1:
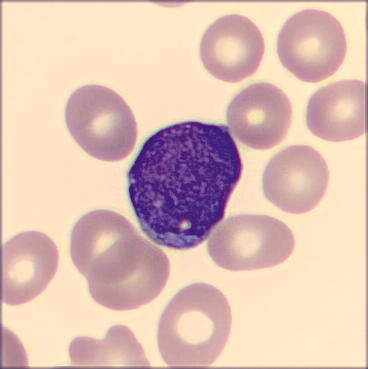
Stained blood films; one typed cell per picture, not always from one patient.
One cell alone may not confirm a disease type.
Acute promyelocytic leukemia (AML-M3) cell.
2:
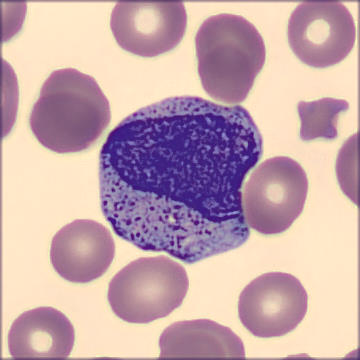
Acute promyelocytic leukemia (AML-M3) cell.
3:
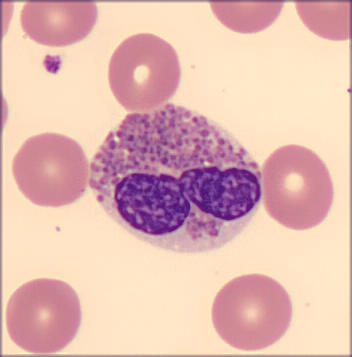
Eosinophil.
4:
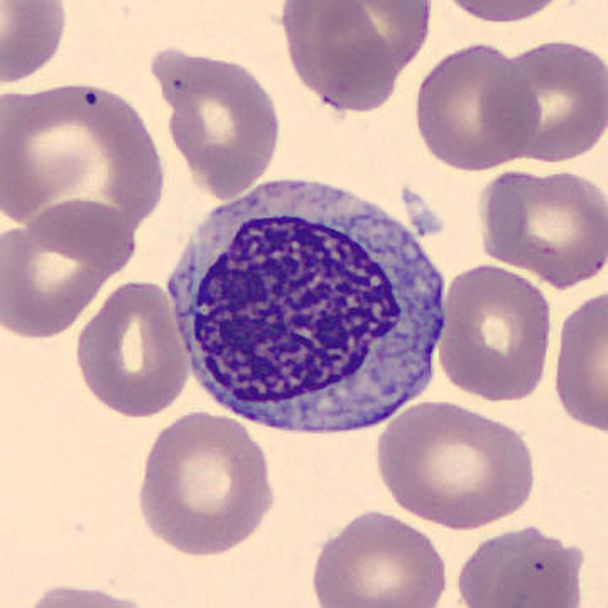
Hyperbasophilic/activated lymphocyte.